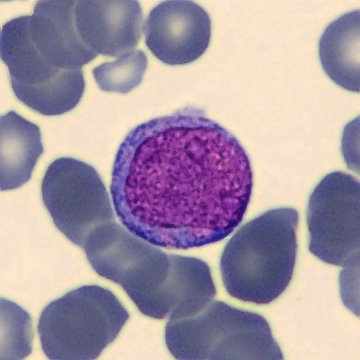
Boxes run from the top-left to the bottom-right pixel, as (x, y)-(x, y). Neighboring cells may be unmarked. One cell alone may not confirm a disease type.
Blood smear, cell morphology.
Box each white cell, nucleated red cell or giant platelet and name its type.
Myeloblast: (109, 103)-(256, 250)
Myeloblast: (305, 168)-(359, 269)